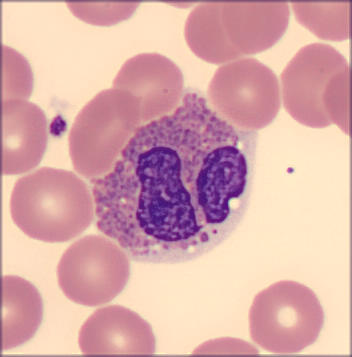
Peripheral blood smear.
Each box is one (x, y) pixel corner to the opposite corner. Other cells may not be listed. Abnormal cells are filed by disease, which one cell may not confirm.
Eosinophil: (91, 92) to (254, 267)